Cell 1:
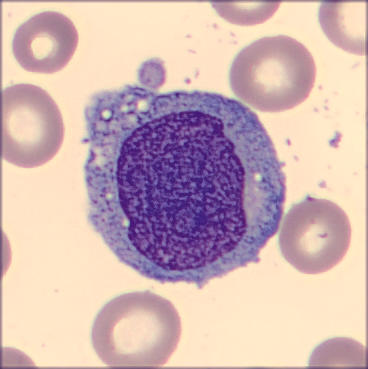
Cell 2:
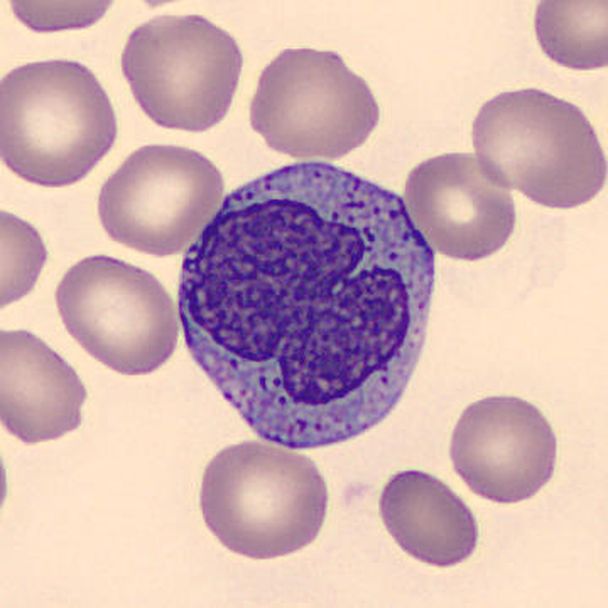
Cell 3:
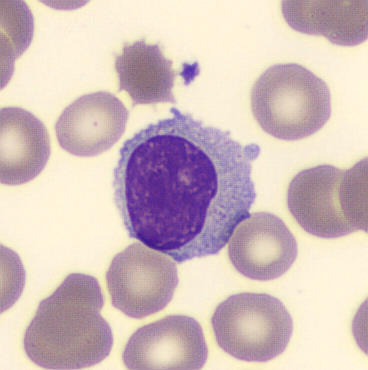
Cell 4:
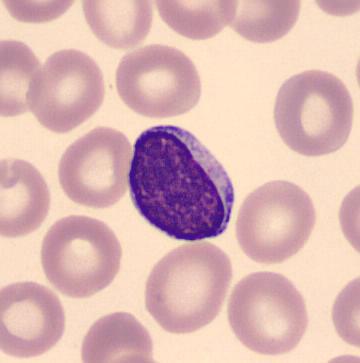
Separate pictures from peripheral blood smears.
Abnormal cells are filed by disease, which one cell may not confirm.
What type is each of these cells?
Cell 1: monoblast
Cell 2: monocyte
Cell 3: hyperbasophilic/activated lymphocyte
Cell 4: chronic lymphocytic leukemia cell